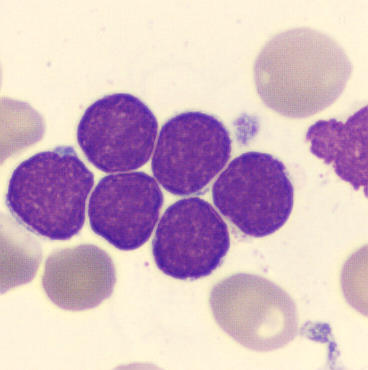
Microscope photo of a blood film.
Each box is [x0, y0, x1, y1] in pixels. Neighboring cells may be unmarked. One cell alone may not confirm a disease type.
Follicular lymphoma cell: [3, 144, 92, 237]
Follicular lymphoma cell: [128, 197, 235, 279]
Follicular lymphoma cell: [152, 109, 231, 195]
Follicular lymphoma cell: [213, 150, 295, 239]
4 cells are marked: follicular lymphoma cell (4).